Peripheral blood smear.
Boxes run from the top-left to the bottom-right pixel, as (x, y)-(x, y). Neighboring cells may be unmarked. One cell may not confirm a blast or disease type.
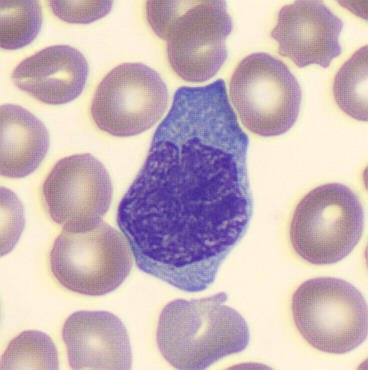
(115, 74)-(258, 298): hyperbasophilic/activated lymphocyte